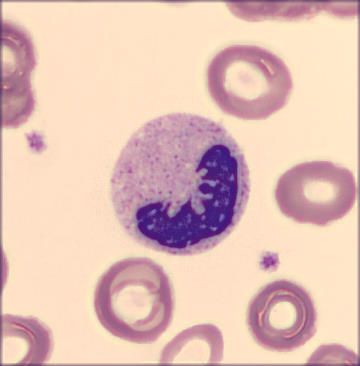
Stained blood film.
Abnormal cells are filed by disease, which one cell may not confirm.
Classified as a neutrophil.